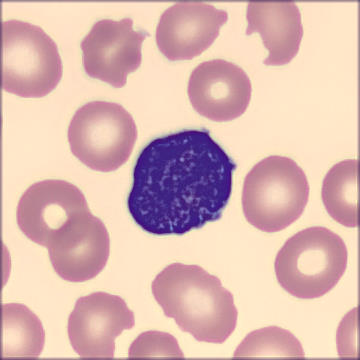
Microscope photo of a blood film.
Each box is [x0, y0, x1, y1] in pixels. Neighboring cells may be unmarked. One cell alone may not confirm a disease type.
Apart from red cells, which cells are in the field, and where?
Undifferentiated blast: [126, 125, 236, 236]